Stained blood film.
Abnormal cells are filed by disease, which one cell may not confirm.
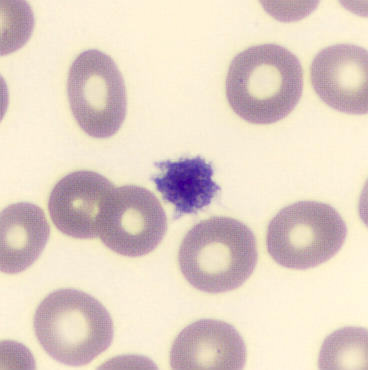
Giant platelet.